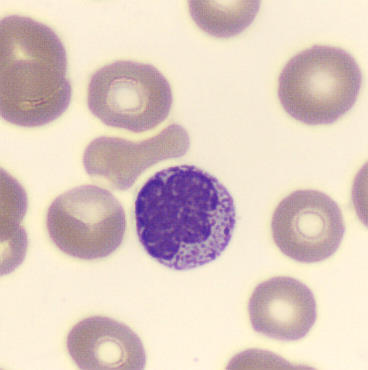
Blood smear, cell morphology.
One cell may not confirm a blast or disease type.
Basophil.